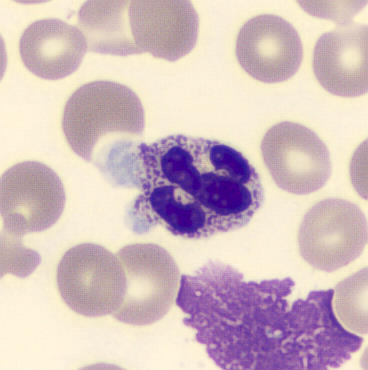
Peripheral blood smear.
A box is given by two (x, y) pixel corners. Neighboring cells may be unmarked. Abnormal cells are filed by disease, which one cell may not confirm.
(113, 130)-(266, 241): neutrophil
(154, 277)-(343, 370): lysed cell